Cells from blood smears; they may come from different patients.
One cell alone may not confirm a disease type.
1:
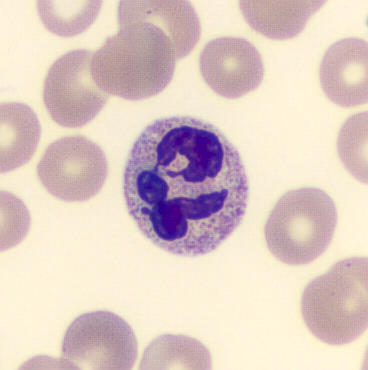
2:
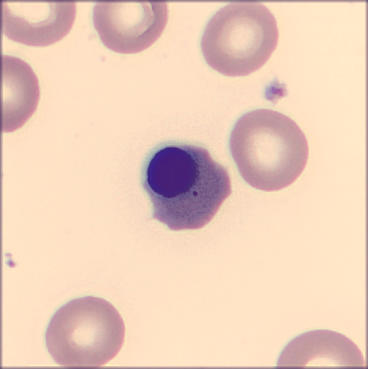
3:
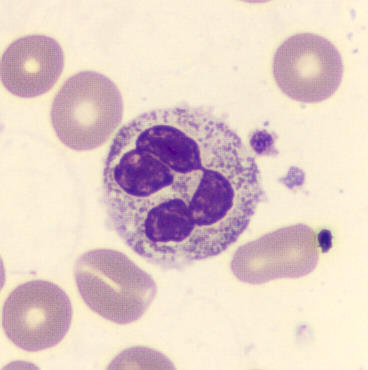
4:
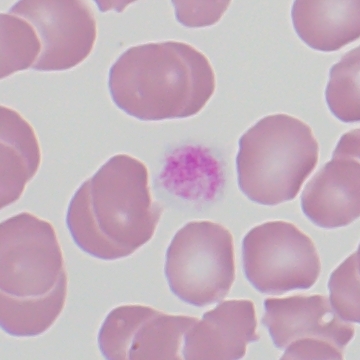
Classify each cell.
1: neutrophil
2: erythroblast
3: neutrophil
4: giant platelet